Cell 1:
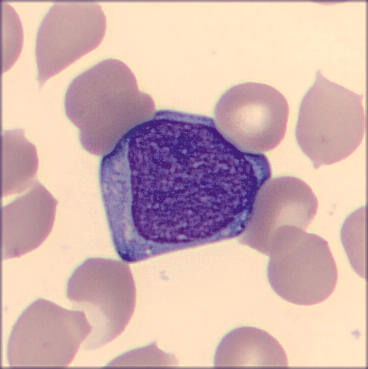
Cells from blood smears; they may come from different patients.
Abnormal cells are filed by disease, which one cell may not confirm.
Hyperbasophilic/activated lymphocyte.
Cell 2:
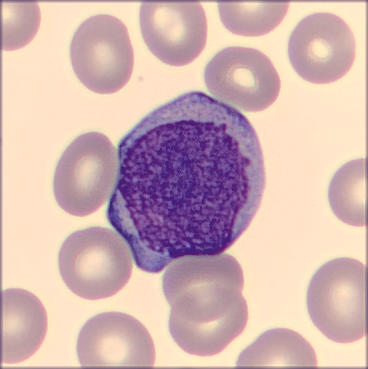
Myeloblast.